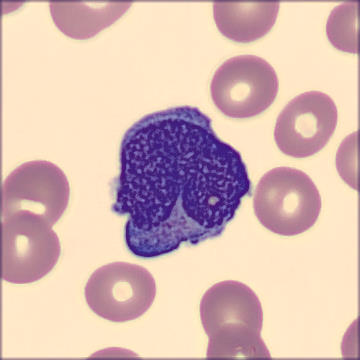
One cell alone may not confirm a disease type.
Blood smear, cell morphology.
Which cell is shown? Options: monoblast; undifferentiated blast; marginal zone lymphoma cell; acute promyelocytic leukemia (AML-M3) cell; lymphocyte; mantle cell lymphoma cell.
This is an acute promyelocytic leukemia (AML-M3) cell.